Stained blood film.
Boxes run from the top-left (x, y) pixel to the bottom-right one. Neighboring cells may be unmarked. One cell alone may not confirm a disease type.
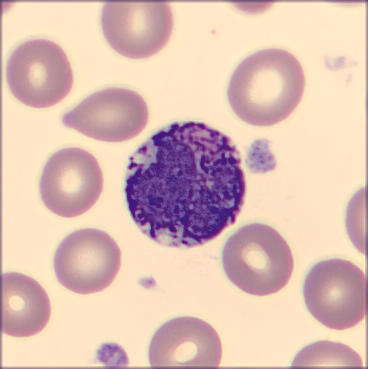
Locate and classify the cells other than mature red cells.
Basophil: (122, 119) to (247, 249)